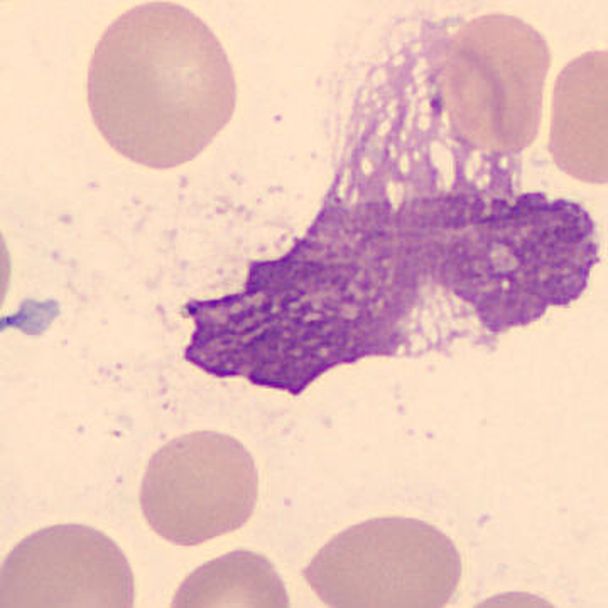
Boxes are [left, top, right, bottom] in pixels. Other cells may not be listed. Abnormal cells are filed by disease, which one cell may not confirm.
Microscope photo of a blood film.
[190, 141, 597, 384]: lysed cell